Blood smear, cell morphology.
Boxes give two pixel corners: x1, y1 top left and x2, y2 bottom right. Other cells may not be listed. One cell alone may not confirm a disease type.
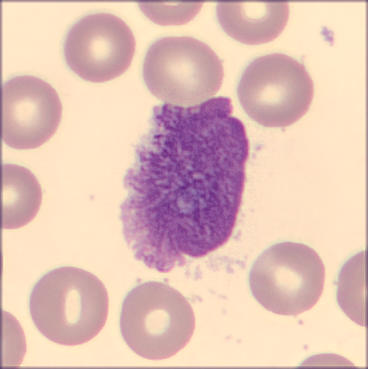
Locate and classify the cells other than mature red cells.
Lysed cell: x1=118 y1=95 x2=252 y2=271